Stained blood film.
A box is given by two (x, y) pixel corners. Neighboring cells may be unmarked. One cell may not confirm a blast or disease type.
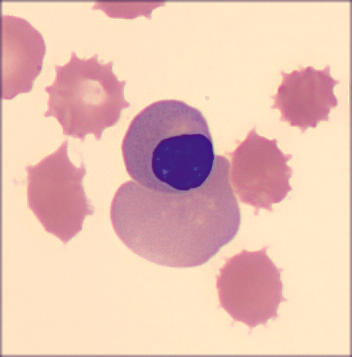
(120, 104)-(214, 198): erythroblast